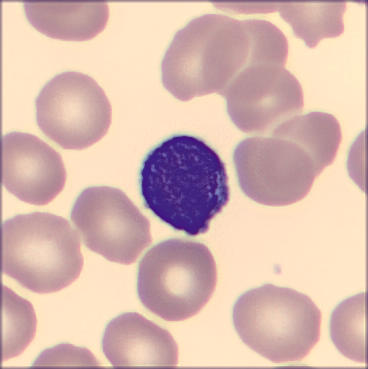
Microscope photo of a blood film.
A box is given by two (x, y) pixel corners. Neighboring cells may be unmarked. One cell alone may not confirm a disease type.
Lymphocyte: (137, 131)-(229, 235)